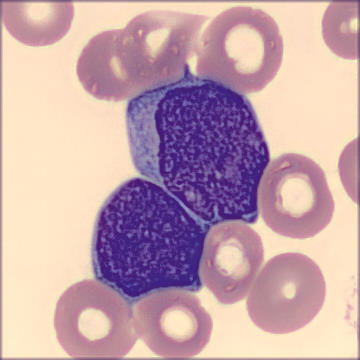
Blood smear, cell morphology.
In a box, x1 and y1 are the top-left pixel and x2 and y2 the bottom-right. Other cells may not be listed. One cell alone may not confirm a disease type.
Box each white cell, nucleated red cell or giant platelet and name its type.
Undifferentiated blast: x1=89 y1=176 x2=211 y2=302
Undifferentiated blast: x1=125 y1=71 x2=270 y2=224